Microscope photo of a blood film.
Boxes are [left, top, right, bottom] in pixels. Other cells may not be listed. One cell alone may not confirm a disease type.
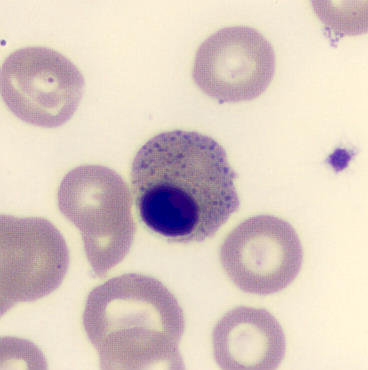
[130, 126, 241, 244]: erythroblast